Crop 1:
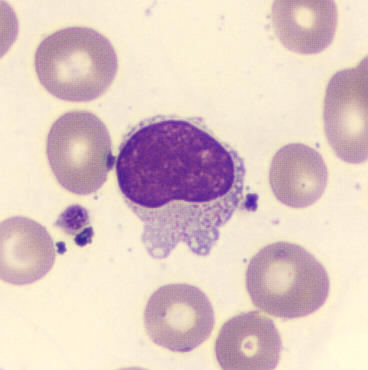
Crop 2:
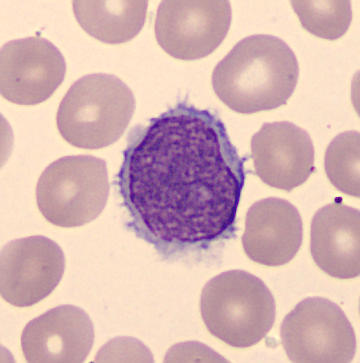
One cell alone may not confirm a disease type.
Separate pictures from peripheral blood smears.
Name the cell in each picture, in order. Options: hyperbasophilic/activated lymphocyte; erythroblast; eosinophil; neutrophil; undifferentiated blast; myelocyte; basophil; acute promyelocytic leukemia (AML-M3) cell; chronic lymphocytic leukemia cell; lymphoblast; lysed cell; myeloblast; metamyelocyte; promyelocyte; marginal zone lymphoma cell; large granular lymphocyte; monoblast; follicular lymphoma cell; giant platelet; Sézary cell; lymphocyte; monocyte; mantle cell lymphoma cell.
Crop 1: large granular lymphocyte
Crop 2: mantle cell lymphoma cell